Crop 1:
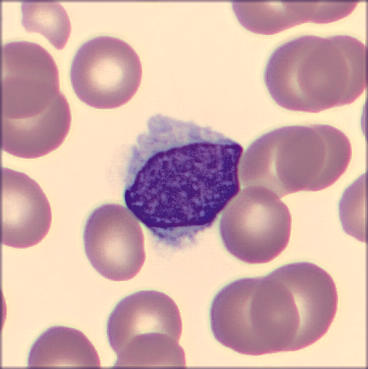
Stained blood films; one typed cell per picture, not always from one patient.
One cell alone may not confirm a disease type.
Lymphocyte.
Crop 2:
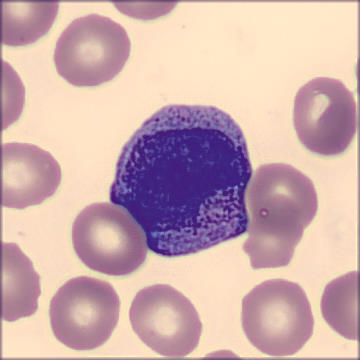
Acute promyelocytic leukemia (AML-M3) cell.
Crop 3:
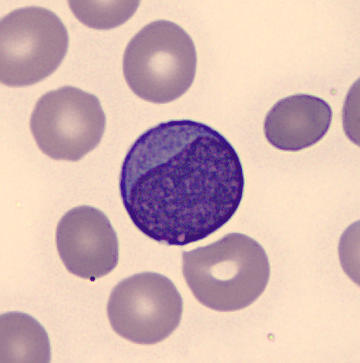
Myeloblast.
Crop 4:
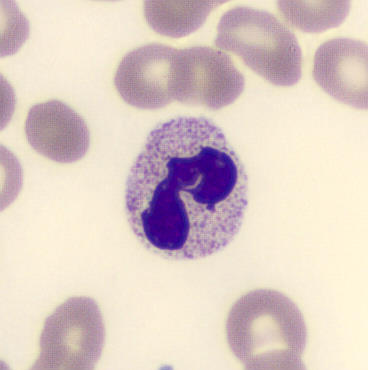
Neutrophil.
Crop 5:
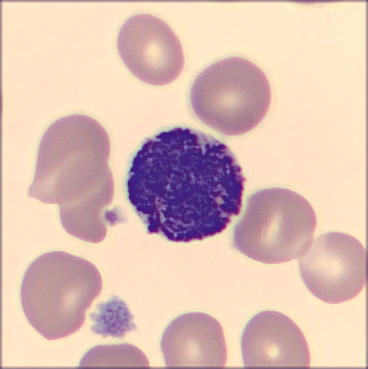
Basophil.
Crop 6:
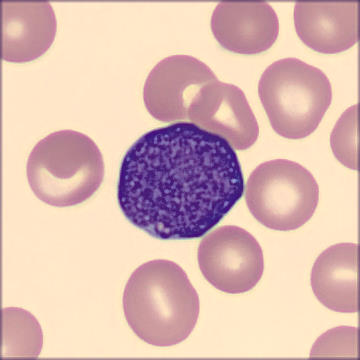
Undifferentiated blast.